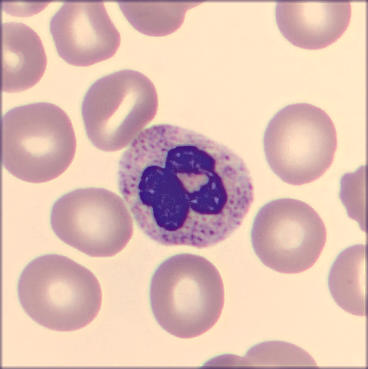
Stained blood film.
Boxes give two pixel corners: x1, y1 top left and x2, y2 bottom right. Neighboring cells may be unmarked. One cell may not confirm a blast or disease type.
x1=117 y1=122 x2=254 y2=250: neutrophil